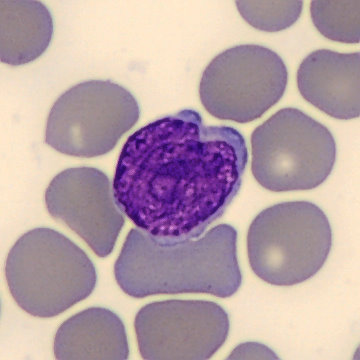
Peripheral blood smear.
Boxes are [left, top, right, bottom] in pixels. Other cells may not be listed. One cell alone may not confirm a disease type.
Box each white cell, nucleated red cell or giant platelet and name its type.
Follicular lymphoma cell: [110, 105, 249, 242]